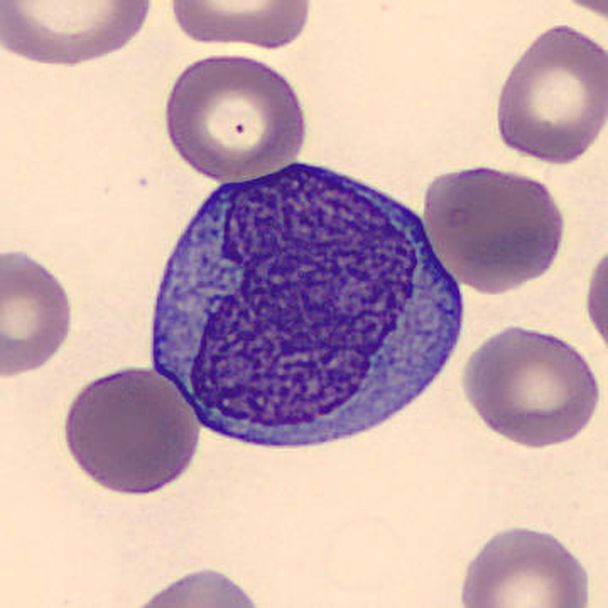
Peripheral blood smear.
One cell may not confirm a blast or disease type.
Cell type: monoblast.